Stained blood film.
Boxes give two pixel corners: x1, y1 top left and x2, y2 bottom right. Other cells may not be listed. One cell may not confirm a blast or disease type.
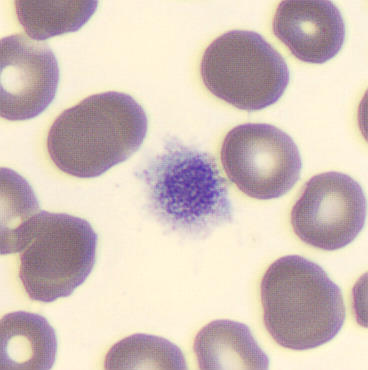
x1=139 y1=137 x2=232 y2=242: giant platelet